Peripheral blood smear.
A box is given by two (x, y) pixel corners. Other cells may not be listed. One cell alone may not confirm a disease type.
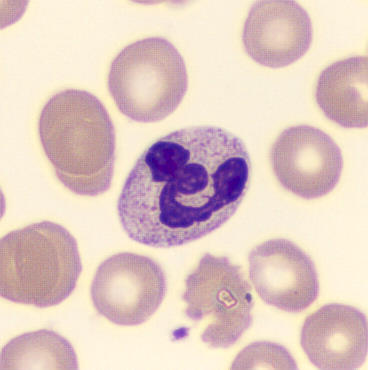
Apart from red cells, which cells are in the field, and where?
Neutrophil: (114, 122)-(254, 251)